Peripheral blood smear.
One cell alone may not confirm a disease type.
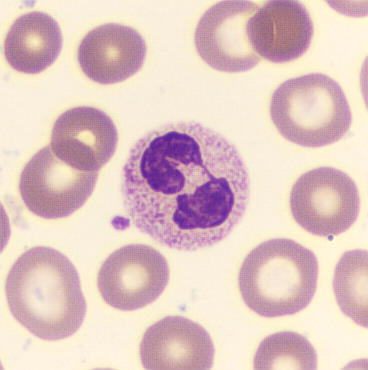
The cell is a neutrophil.